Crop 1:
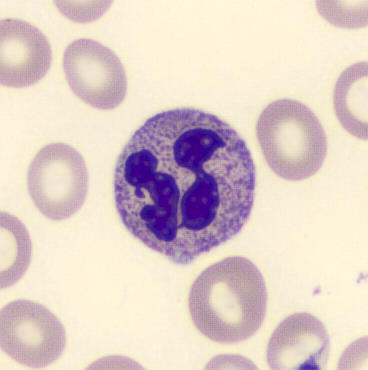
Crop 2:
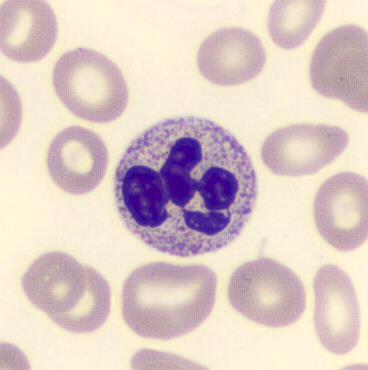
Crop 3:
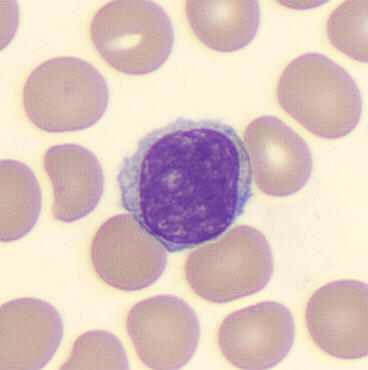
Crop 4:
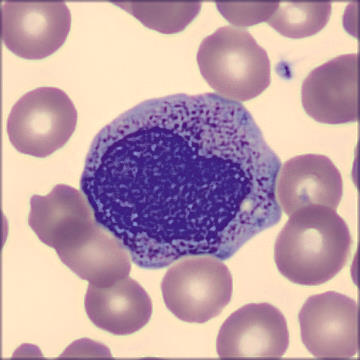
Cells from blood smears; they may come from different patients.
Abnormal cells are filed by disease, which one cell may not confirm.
Crop 1: neutrophil
Crop 2: neutrophil
Crop 3: mantle cell lymphoma cell
Crop 4: acute promyelocytic leukemia (AML-M3) cell